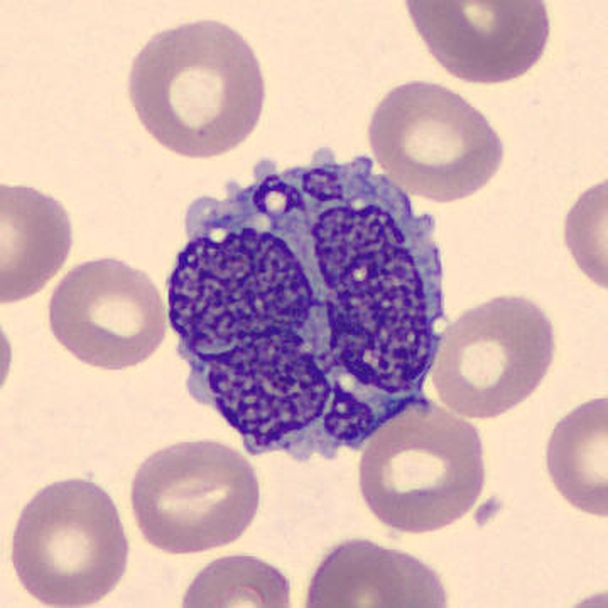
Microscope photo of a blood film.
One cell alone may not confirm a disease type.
The cell is a monocyte.